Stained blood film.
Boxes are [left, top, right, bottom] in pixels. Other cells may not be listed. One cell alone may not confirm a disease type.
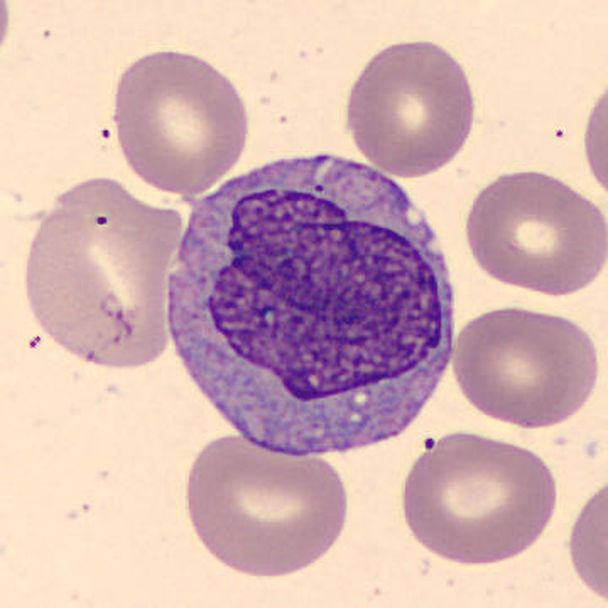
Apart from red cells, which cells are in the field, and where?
Monocyte: [167, 147, 458, 462]